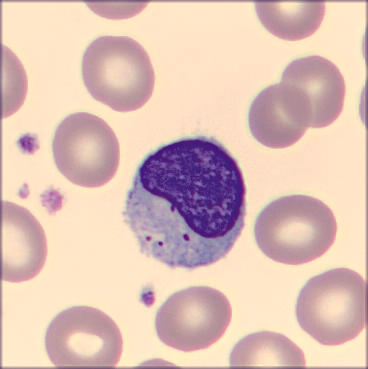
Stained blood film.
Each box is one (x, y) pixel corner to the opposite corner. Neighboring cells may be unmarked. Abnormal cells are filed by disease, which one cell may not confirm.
(123, 133) to (247, 271): large granular lymphocyte